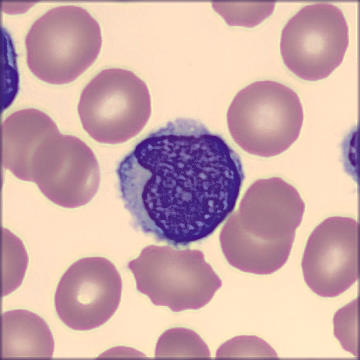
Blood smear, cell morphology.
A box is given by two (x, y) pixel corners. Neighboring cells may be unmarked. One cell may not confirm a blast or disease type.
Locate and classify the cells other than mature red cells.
Chronic lymphocytic leukemia cell: (0, 10)-(21, 124)
Chronic lymphocytic leukemia cell: (115, 116)-(246, 247)
Chronic lymphocytic leukemia cell: (339, 113)-(359, 197)
3 cells are marked: chronic lymphocytic leukemia cell (3).